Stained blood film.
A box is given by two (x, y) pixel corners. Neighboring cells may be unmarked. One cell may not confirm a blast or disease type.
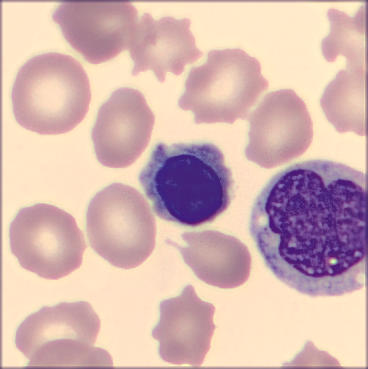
Erythroblast: (139, 139)-(232, 225)
Monocyte: (245, 152)-(368, 287)